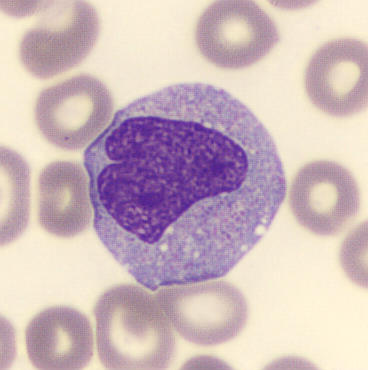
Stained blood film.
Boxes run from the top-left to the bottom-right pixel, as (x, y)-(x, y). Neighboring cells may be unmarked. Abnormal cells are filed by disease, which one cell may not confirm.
Monocyte: (84, 74)-(288, 291)